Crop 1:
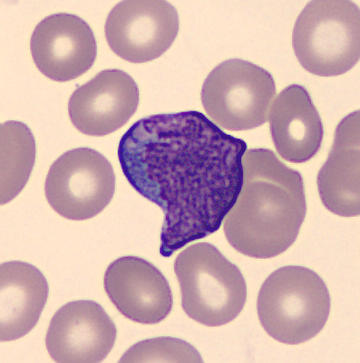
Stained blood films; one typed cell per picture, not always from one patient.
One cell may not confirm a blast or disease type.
Lymphoblast.
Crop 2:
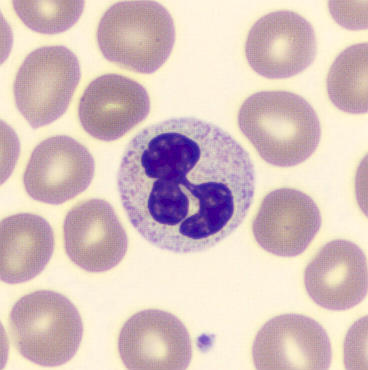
Neutrophil.
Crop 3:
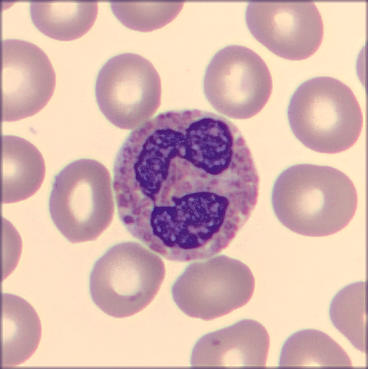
Eosinophil.
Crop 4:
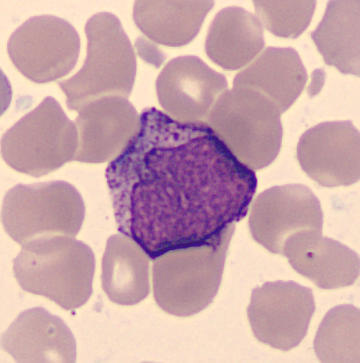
Myelocyte.